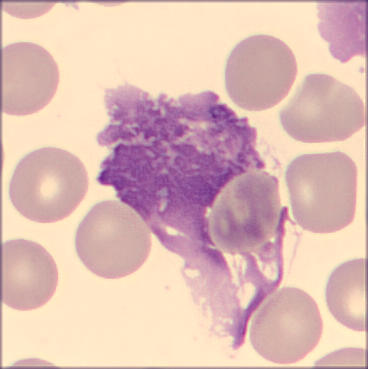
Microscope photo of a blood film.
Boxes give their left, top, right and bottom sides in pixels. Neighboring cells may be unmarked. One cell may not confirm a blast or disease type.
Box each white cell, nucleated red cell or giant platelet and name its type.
Lysed cell: left=95, top=82, right=265, bottom=288